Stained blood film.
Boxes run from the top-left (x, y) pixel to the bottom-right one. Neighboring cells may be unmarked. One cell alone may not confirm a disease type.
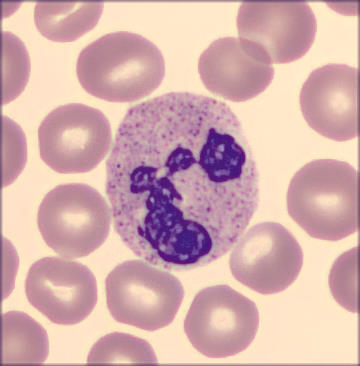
Neutrophil: (104, 89) to (260, 271)